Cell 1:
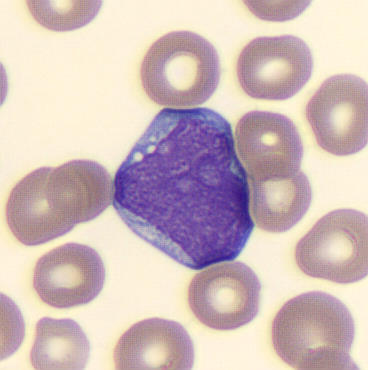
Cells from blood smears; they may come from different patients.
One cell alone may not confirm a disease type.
Undifferentiated blast.
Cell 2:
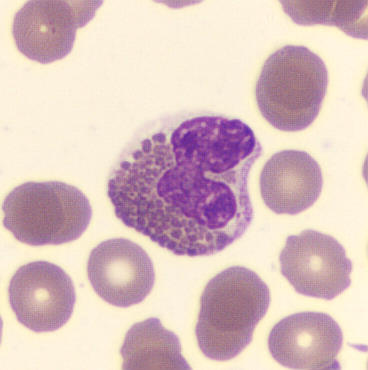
Eosinophil.
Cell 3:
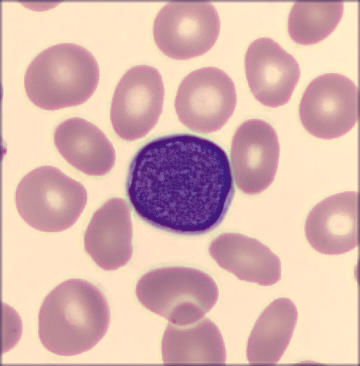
Lymphoblast.
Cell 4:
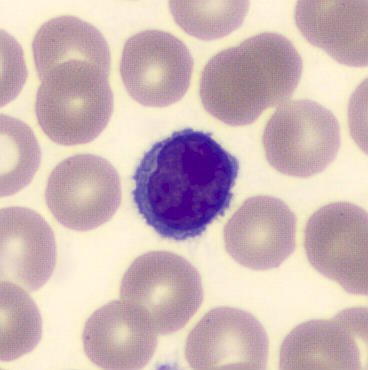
Lymphocyte.